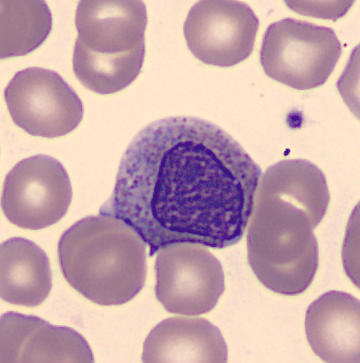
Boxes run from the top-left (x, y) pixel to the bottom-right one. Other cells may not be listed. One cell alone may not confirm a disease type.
Microscope photo of a blood film.
Myelocyte: (103, 115) to (261, 255)